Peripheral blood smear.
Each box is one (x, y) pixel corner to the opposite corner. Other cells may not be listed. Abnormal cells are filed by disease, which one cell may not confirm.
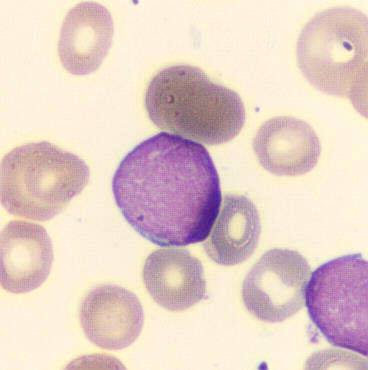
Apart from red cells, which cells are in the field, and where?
Lymphoblast: (110, 129) to (223, 250)
Lymphoblast: (287, 260) to (368, 351)